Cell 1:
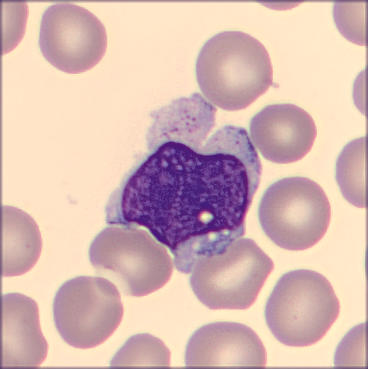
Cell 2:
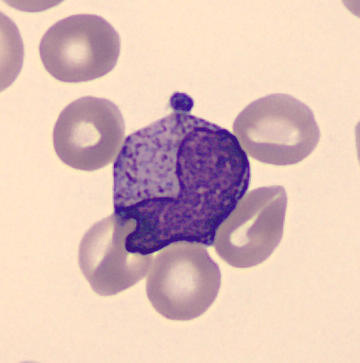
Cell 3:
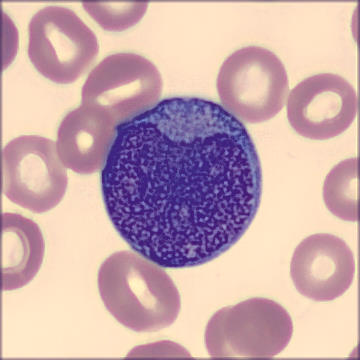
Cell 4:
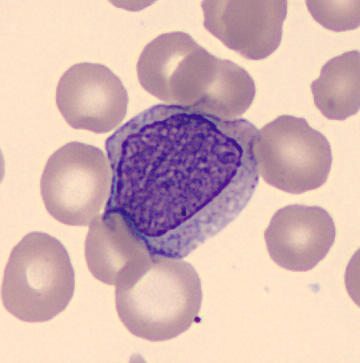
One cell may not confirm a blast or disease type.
Separate pictures from peripheral blood smears.
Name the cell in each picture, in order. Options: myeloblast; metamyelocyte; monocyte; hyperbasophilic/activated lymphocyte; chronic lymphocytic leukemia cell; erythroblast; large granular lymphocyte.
Cell 1: large granular lymphocyte
Cell 2: metamyelocyte
Cell 3: myeloblast
Cell 4: monocyte